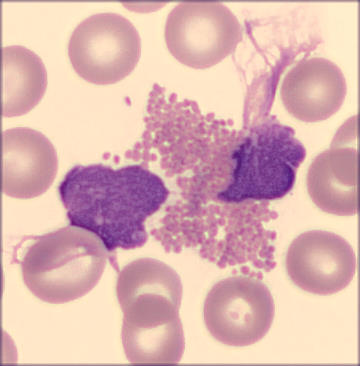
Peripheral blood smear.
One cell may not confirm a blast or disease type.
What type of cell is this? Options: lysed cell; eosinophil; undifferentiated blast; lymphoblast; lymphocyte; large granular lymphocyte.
This is a lysed cell.